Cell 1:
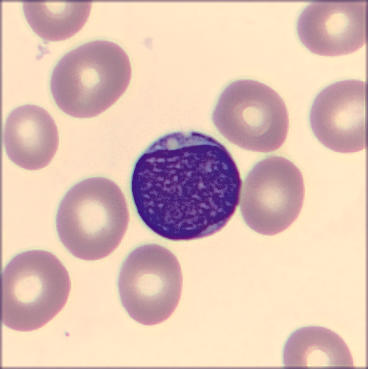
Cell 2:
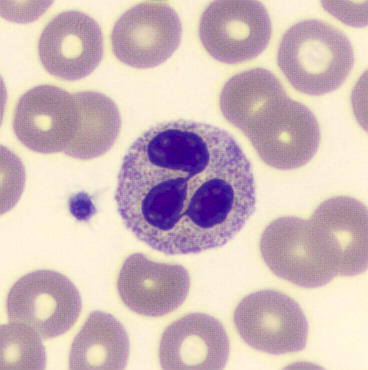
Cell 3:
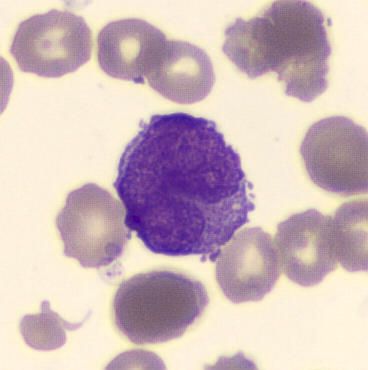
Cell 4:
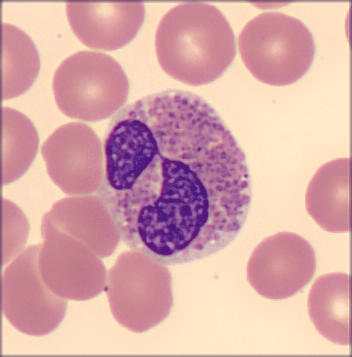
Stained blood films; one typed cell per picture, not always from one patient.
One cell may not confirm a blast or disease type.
Cell 1: lymphoblast
Cell 2: neutrophil
Cell 3: acute promyelocytic leukemia (AML-M3) cell
Cell 4: eosinophil